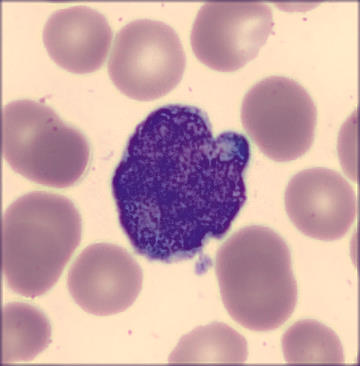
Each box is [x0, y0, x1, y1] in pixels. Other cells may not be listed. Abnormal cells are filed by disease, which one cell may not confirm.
Microscope photo of a blood film.
[109, 104, 249, 264]: acute promyelocytic leukemia (AML-M3) cell